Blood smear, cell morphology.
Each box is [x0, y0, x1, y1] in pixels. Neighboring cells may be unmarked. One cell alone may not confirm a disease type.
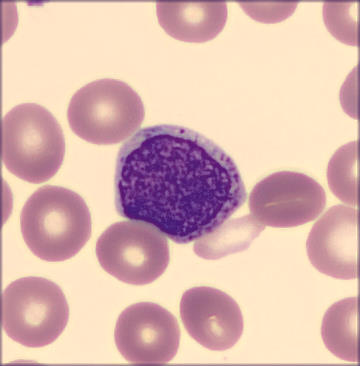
[112, 121, 245, 245]: myelocyte